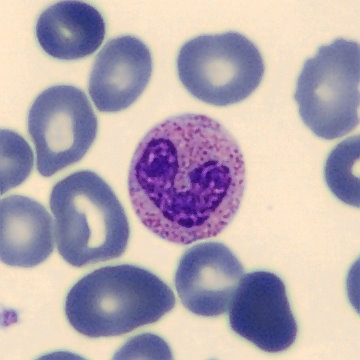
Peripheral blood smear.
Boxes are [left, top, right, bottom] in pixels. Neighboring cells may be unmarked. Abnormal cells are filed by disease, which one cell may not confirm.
[126, 112, 249, 245]: neutrophil